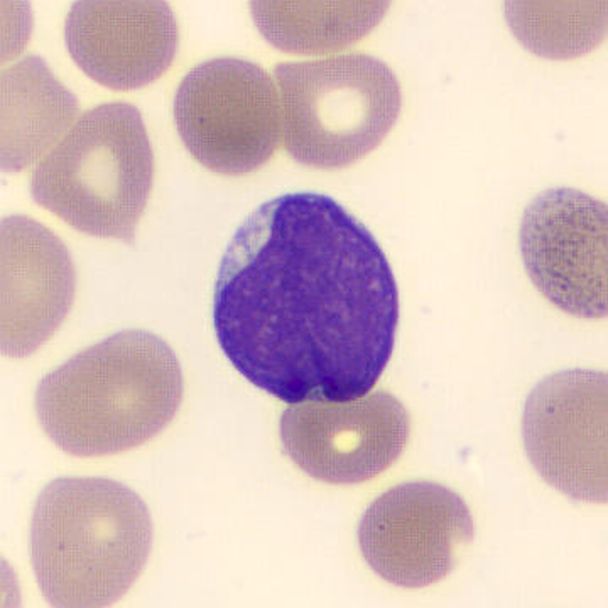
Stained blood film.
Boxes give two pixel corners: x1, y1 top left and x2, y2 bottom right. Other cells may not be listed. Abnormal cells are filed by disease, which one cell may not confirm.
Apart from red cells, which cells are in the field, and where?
Undifferentiated blast: x1=208 y1=187 x2=406 y2=405